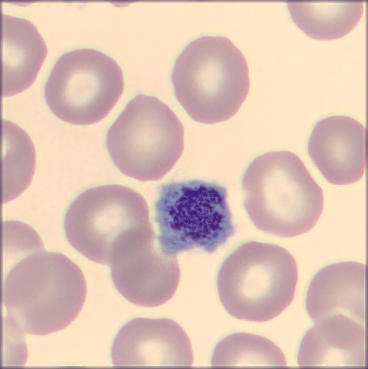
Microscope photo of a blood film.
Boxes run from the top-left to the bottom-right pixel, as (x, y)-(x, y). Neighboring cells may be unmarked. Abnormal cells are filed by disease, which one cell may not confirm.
Giant platelet: (151, 179)-(236, 255)